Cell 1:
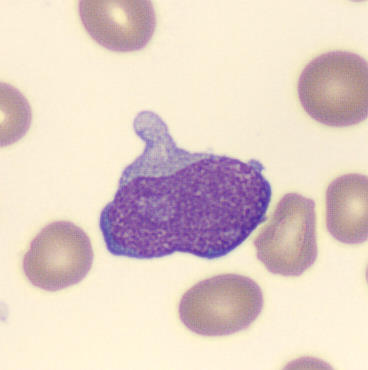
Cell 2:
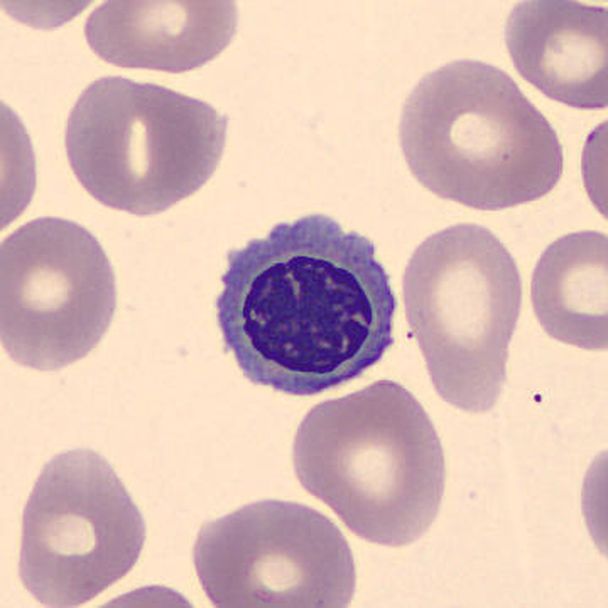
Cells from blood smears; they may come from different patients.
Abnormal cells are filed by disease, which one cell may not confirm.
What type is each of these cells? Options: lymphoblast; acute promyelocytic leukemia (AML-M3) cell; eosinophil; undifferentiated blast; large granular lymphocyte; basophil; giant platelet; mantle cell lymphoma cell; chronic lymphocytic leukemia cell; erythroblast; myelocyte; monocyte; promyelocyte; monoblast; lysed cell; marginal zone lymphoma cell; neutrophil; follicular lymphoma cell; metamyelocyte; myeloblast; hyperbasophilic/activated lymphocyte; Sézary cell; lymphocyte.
Cell 1: undifferentiated blast
Cell 2: erythroblast